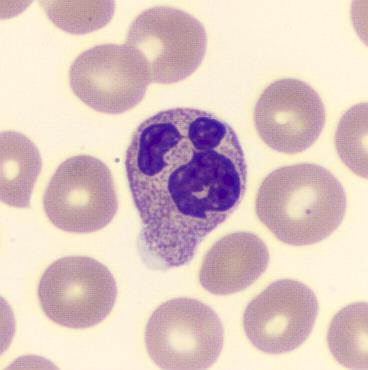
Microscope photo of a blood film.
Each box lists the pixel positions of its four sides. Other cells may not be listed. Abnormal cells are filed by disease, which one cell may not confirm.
Neutrophil: left=122, top=104, right=249, bottom=269